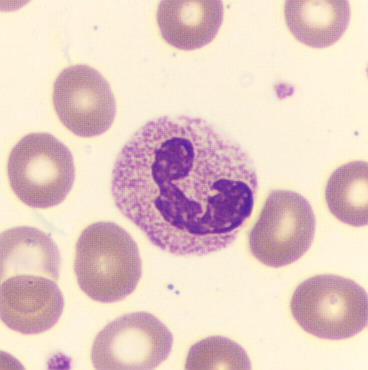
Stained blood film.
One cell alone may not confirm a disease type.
Neutrophil.